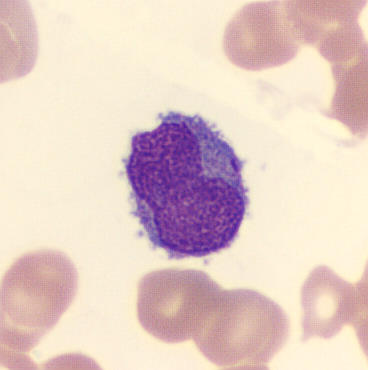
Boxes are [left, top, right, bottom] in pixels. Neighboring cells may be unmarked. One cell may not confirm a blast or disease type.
Blood smear, cell morphology.
Acute promyelocytic leukemia (AML-M3) cell: [122, 108, 252, 262]